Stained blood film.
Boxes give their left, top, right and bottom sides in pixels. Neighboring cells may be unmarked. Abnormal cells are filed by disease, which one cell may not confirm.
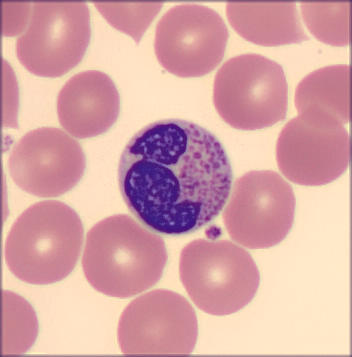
left=118, top=116, right=233, bottom=236: eosinophil